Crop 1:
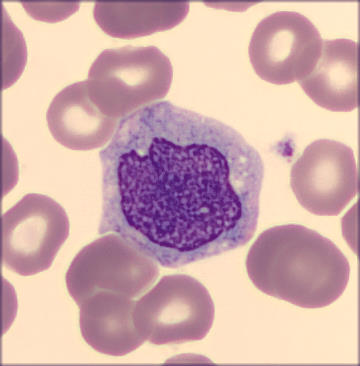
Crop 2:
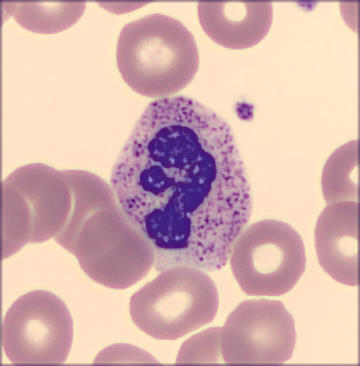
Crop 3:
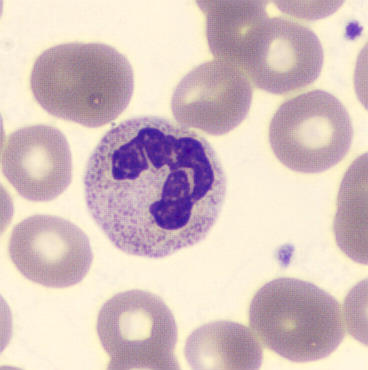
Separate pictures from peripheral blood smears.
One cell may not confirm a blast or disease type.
Crop 1: monocyte
Crop 2: neutrophil
Crop 3: neutrophil